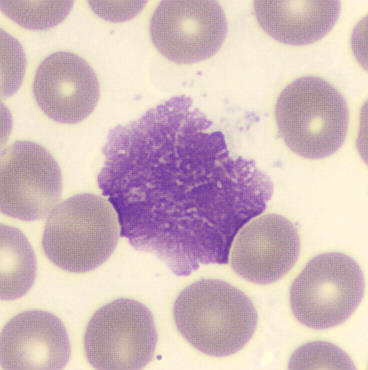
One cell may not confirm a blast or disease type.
Peripheral blood smear.
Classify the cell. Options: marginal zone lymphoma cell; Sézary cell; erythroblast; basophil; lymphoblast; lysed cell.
The cell is a lysed cell.